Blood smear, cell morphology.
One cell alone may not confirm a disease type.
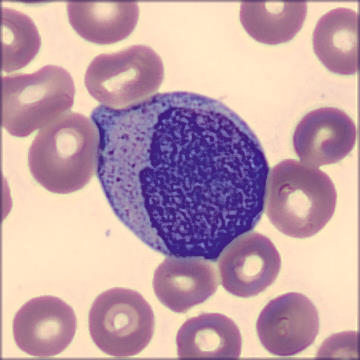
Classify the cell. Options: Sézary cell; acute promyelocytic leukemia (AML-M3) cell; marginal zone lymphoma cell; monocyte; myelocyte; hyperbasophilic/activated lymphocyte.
Acute promyelocytic leukemia (AML-M3) cell.